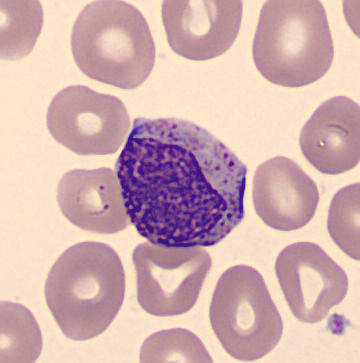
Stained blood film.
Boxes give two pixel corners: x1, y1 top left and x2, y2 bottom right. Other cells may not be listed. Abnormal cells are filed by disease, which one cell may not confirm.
Myelocyte: x1=113 y1=116 x2=247 y2=254